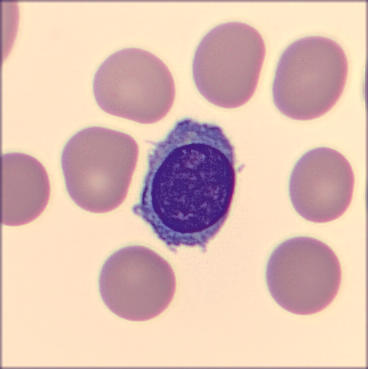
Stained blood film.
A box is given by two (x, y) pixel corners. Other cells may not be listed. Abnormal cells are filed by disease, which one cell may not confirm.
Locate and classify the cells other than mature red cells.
Lymphocyte: (137, 118)-(238, 250)